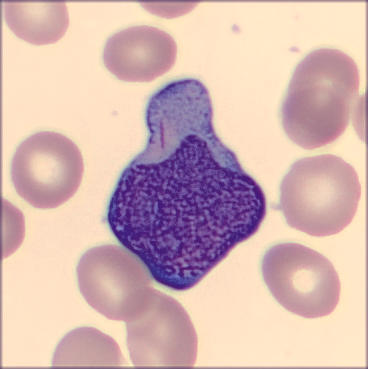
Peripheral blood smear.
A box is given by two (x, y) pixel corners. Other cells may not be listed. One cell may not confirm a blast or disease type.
Undifferentiated blast: (101, 63)-(265, 225)